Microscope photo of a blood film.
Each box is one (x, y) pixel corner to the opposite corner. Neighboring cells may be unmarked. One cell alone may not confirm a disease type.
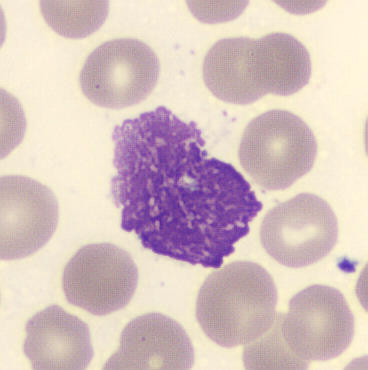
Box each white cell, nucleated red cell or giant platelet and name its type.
Lysed cell: (108, 106) to (260, 269)